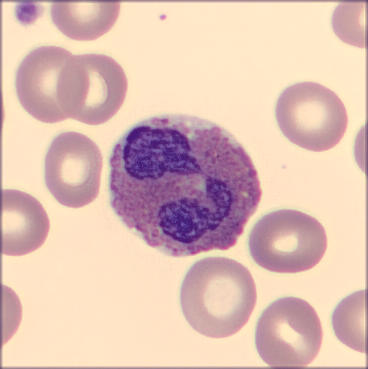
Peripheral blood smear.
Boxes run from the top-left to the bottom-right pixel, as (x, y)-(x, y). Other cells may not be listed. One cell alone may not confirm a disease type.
Eosinophil: (103, 112)-(260, 260)